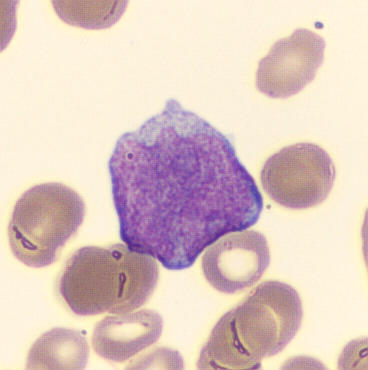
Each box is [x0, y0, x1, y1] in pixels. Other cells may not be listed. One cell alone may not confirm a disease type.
Stained blood film.
[105, 101, 264, 271]: acute promyelocytic leukemia (AML-M3) cell